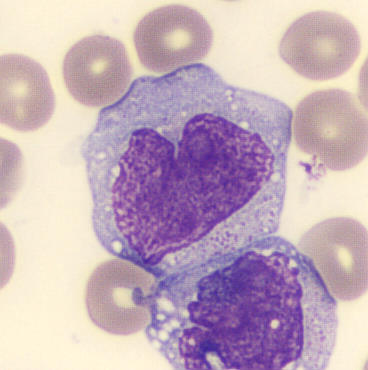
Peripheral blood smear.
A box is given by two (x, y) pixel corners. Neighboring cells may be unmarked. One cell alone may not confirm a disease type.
(78, 41)-(286, 330): monocyte
(128, 274)-(336, 370): monocyte